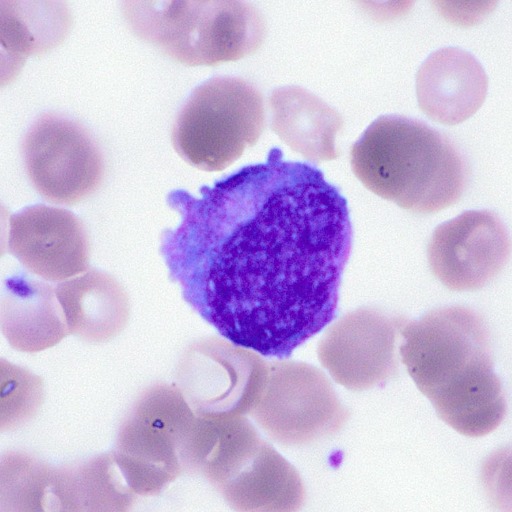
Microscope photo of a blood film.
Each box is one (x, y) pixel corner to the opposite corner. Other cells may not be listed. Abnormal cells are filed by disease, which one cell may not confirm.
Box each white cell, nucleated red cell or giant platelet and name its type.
Large granular lymphocyte: (158, 148) to (358, 356)